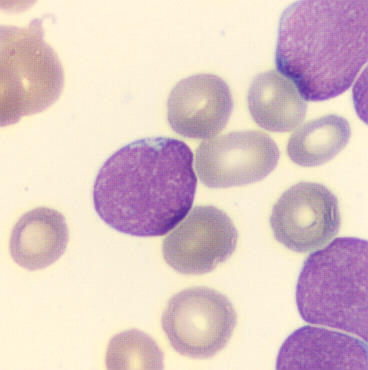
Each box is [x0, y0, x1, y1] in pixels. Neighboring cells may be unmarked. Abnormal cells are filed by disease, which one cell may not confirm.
Stained blood film.
3 cells are marked: lymphoblast (3).
Lymphoblast: [90, 134, 198, 240]
Lymphoblast: [270, 0, 347, 92]
Lymphoblast: [280, 217, 368, 333]